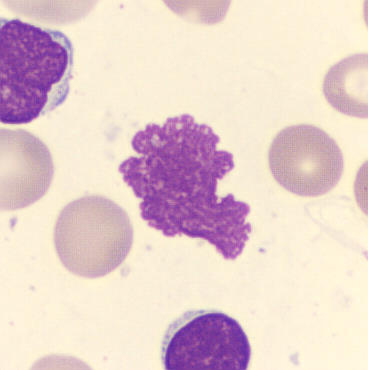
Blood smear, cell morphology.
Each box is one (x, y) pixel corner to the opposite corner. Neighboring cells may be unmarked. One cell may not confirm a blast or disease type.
Lysed cell: (120, 112) to (249, 259)